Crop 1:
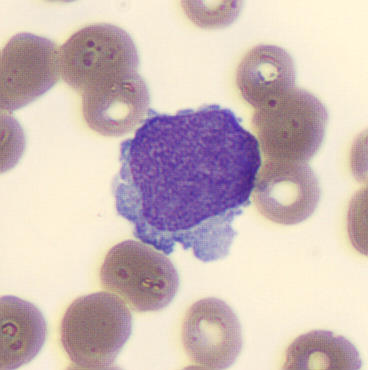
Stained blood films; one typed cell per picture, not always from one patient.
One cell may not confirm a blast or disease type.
Undifferentiated blast.
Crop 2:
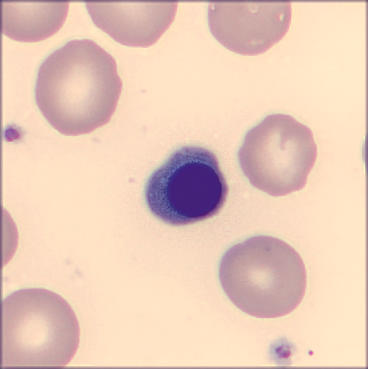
Erythroblast.
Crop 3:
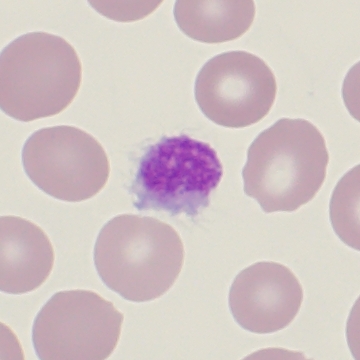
Giant platelet.
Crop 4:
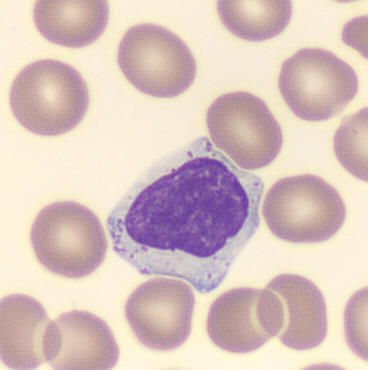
Large granular lymphocyte.